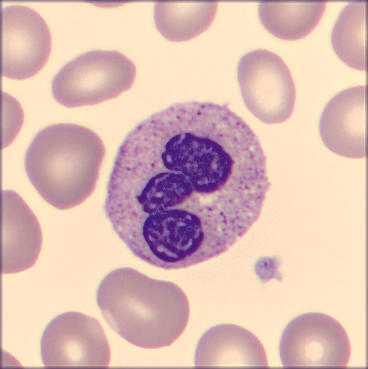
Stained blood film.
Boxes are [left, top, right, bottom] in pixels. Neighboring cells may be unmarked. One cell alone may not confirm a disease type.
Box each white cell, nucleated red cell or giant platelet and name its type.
Neutrophil: [103, 99, 270, 272]